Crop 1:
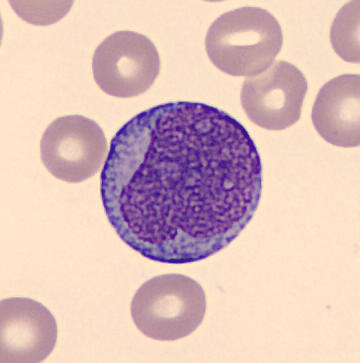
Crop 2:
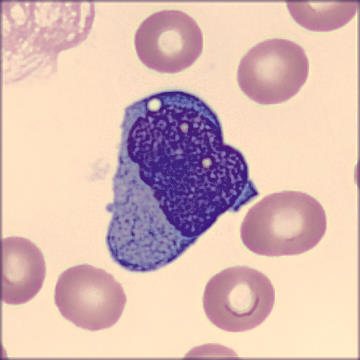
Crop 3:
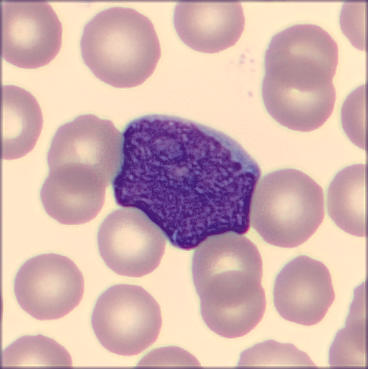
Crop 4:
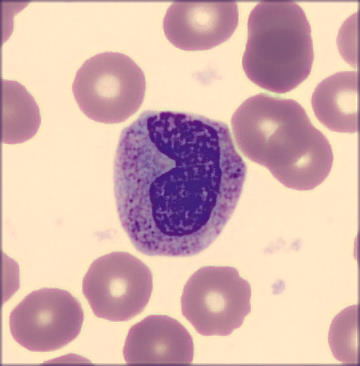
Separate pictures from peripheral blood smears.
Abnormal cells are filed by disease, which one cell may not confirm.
Crop 1: myeloblast
Crop 2: acute promyelocytic leukemia (AML-M3) cell
Crop 3: lymphoblast
Crop 4: metamyelocyte